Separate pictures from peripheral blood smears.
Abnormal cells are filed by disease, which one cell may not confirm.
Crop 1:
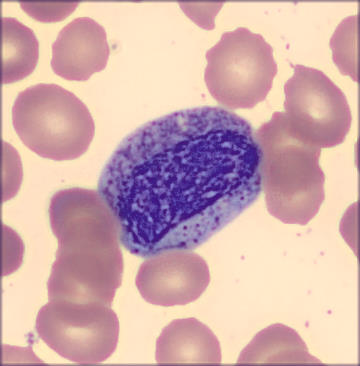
Myelocyte.
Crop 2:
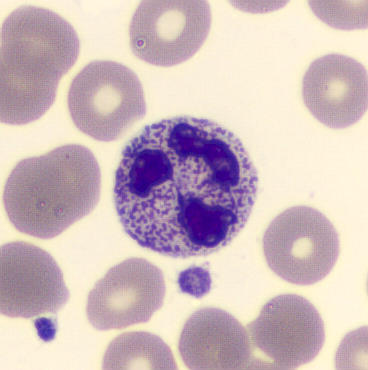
Neutrophil.
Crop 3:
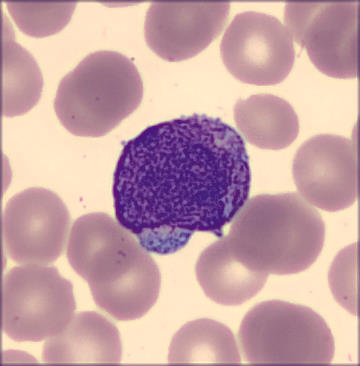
Acute promyelocytic leukemia (AML-M3) cell.